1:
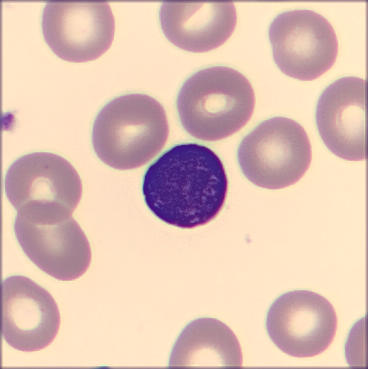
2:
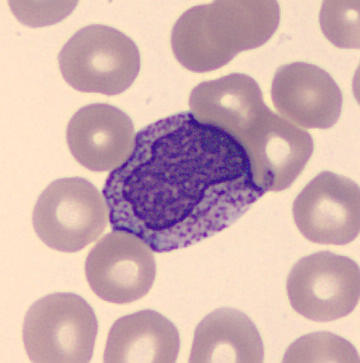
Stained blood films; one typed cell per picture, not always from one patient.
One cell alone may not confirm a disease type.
1: lymphoblast
2: metamyelocyte